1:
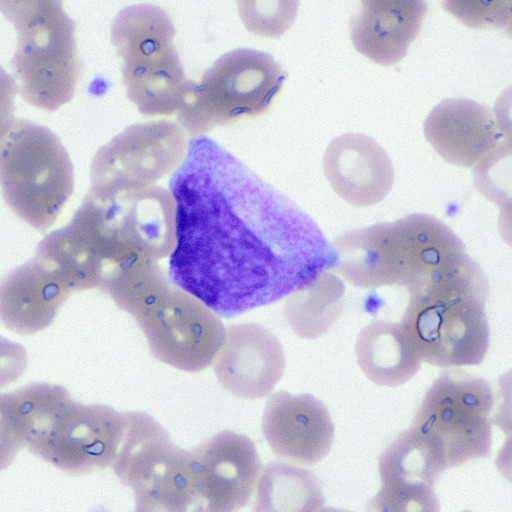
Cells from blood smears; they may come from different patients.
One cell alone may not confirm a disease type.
Promyelocyte.
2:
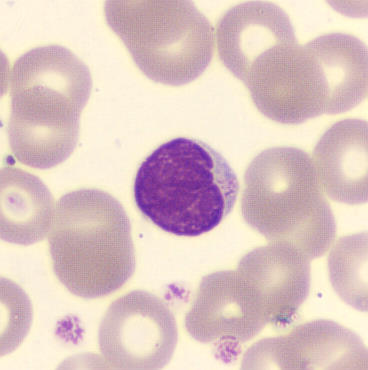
Sézary cell.
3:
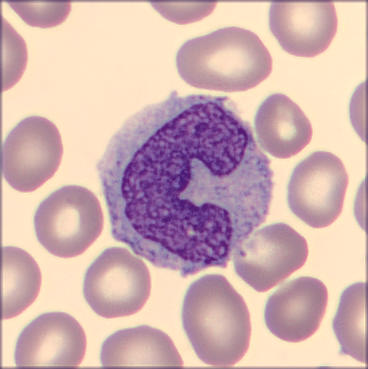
Monocyte.
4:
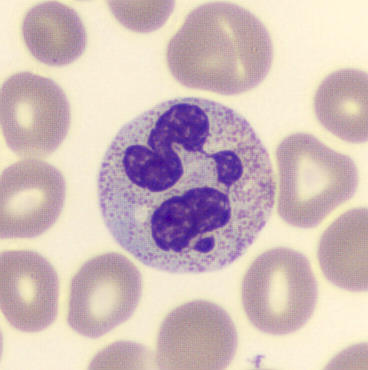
Neutrophil.
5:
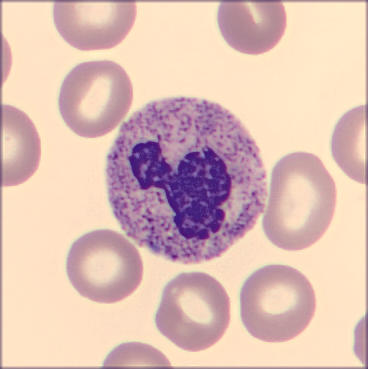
Neutrophil.
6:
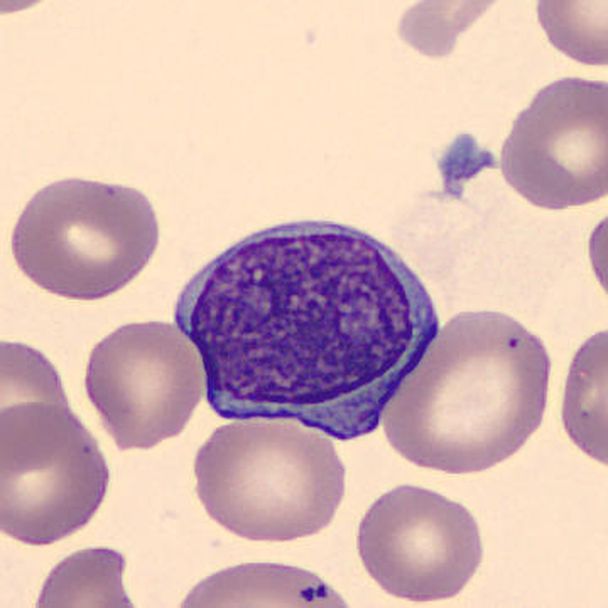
Undifferentiated blast.